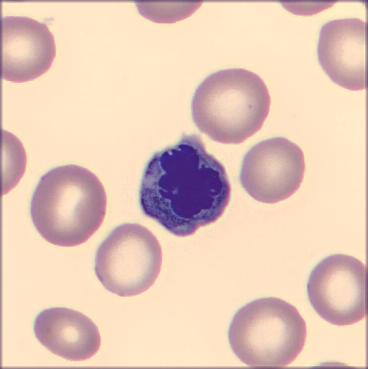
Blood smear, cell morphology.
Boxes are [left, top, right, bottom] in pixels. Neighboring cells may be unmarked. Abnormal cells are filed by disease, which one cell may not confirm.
[136, 134, 230, 237]: erythroblast